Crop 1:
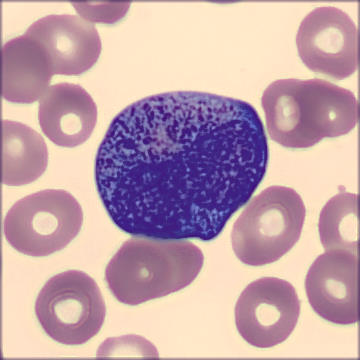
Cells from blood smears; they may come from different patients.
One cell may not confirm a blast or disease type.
Acute promyelocytic leukemia (AML-M3) cell.
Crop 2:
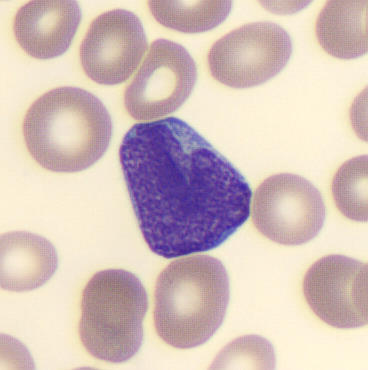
Undifferentiated blast.
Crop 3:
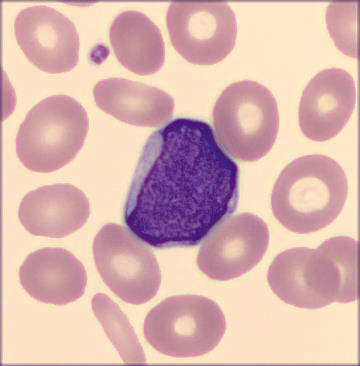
Lymphoblast.
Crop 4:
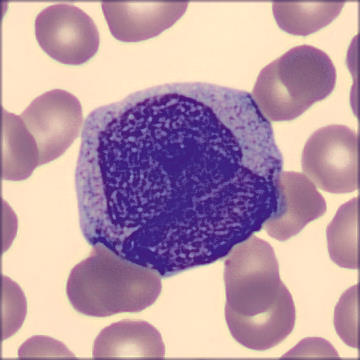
Acute promyelocytic leukemia (AML-M3) cell.